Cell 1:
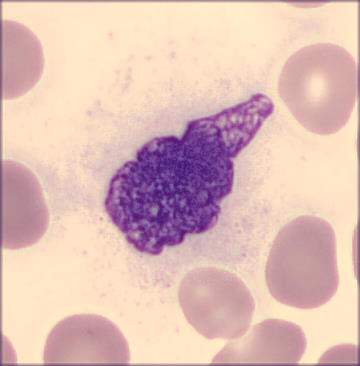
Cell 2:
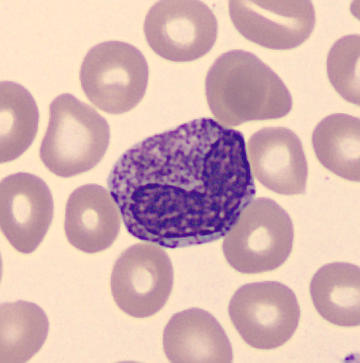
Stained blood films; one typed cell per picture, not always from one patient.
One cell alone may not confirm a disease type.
Cell 1: lysed cell
Cell 2: metamyelocyte